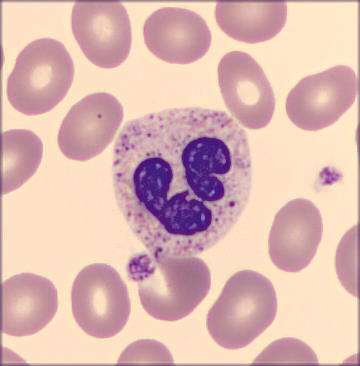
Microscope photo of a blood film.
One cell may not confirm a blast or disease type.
The cell is a neutrophil.